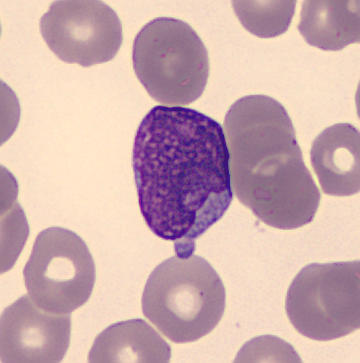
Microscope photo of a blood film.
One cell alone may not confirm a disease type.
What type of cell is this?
This is an undifferentiated blast.